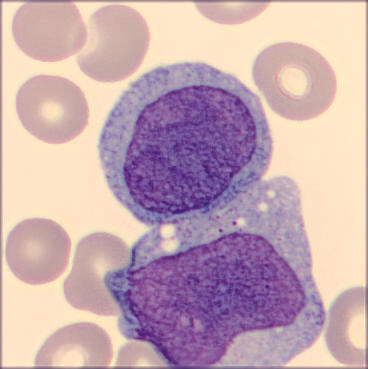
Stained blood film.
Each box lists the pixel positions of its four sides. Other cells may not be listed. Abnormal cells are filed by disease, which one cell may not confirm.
left=96, top=61, right=269, bottom=227: monoblast
left=107, top=176, right=324, bottom=367: monoblast